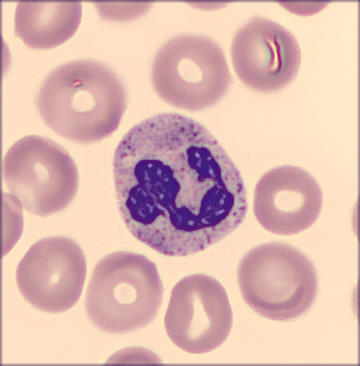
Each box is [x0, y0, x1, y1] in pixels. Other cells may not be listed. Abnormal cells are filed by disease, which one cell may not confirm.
Microscope photo of a blood film.
Neutrophil: [109, 113, 247, 259]